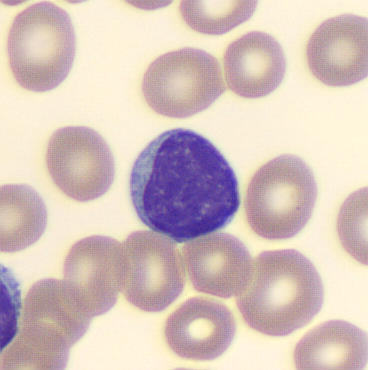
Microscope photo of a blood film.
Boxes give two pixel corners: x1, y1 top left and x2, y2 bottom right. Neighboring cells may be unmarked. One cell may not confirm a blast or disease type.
Chronic lymphocytic leukemia cell: x1=0 y1=244 x2=25 y2=367
Chronic lymphocytic leukemia cell: x1=127 y1=124 x2=242 y2=243